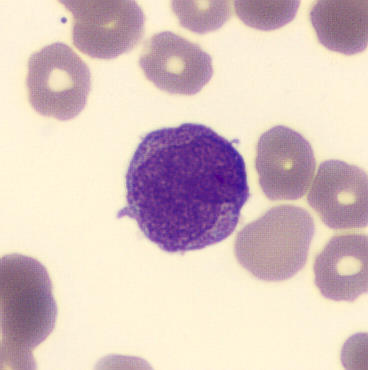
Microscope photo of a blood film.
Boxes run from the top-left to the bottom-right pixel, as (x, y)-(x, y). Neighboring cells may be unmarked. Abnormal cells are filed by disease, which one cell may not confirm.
Acute promyelocytic leukemia (AML-M3) cell: (122, 119)-(251, 257)